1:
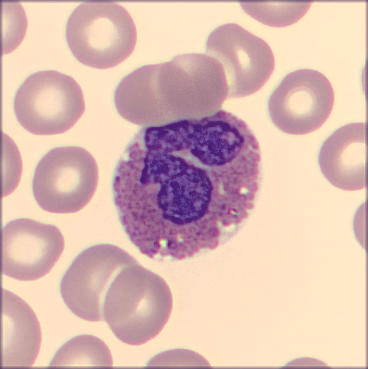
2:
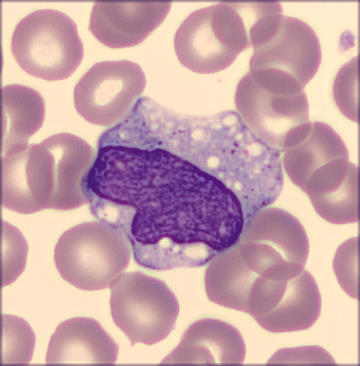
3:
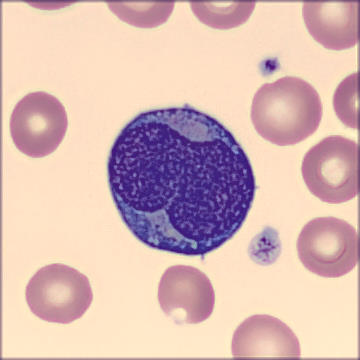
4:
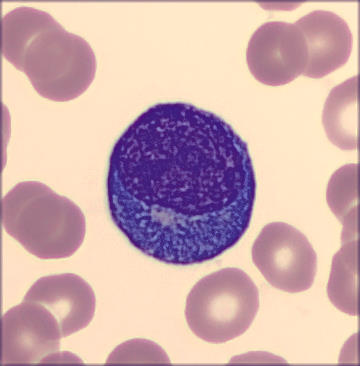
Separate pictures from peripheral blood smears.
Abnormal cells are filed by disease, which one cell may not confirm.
1: eosinophil
2: monocyte
3: acute promyelocytic leukemia (AML-M3) cell
4: hyperbasophilic/activated lymphocyte